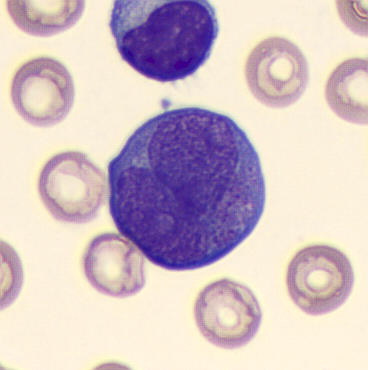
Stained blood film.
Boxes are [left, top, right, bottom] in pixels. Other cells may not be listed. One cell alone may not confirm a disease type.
[86, 0, 217, 75]: lymphocyte
[102, 101, 272, 274]: acute promyelocytic leukemia (AML-M3) cell